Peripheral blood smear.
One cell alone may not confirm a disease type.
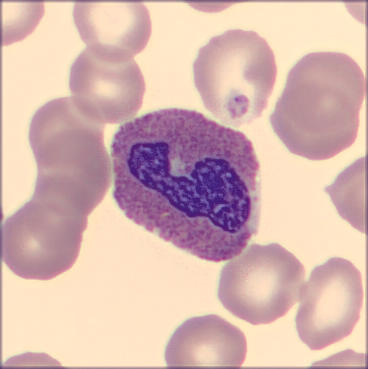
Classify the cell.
Eosinophil.